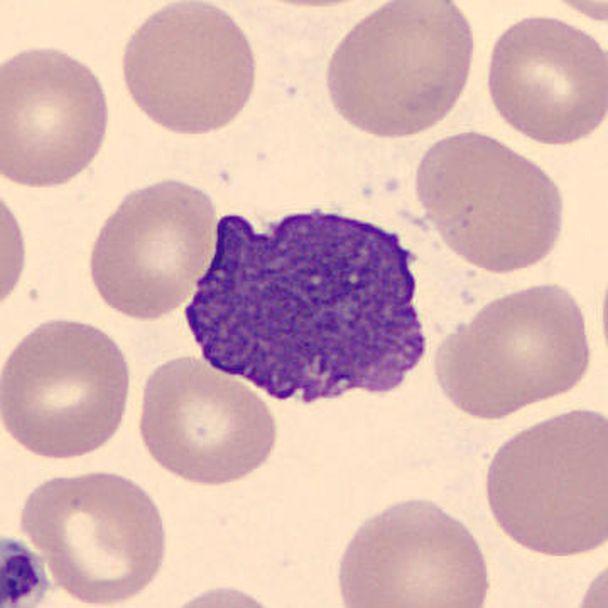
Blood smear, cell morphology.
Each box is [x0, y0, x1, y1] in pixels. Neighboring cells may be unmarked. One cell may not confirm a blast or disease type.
Lysed cell: [187, 205, 427, 406]